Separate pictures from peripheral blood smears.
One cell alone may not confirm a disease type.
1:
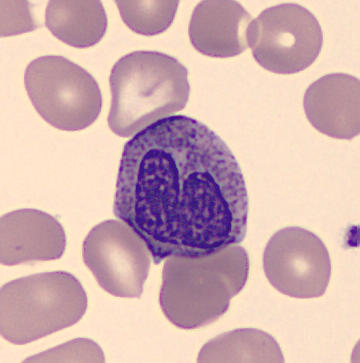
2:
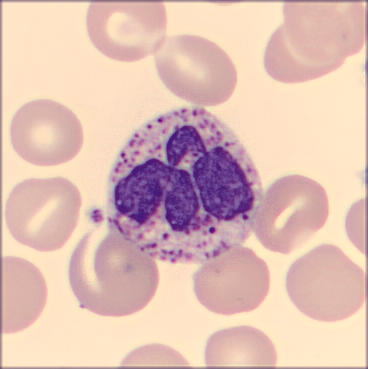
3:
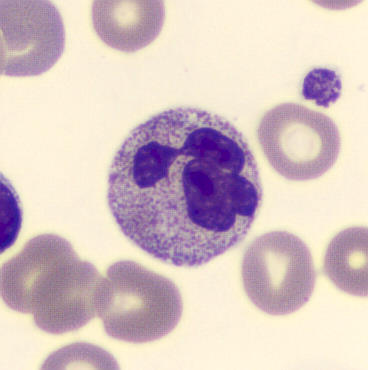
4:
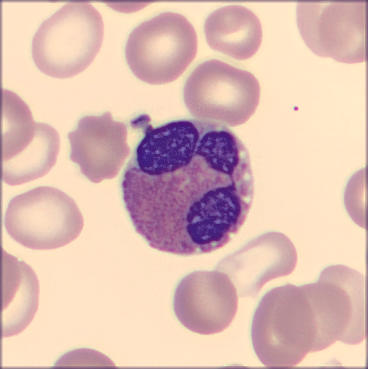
1: metamyelocyte
2: basophil
3: neutrophil
4: eosinophil